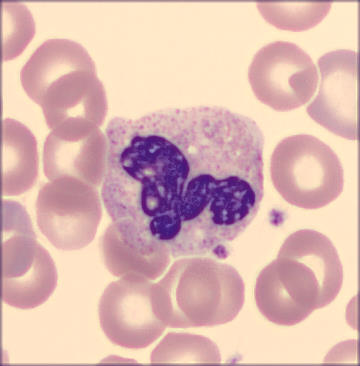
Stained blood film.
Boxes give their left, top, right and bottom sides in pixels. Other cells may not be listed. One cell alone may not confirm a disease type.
Neutrophil: left=99, top=102, right=266, bottom=259